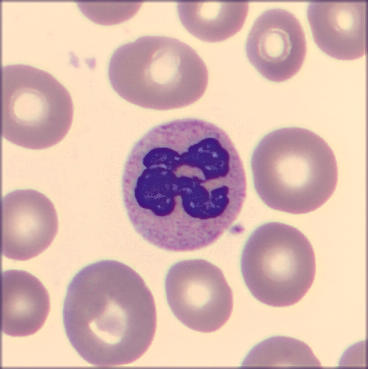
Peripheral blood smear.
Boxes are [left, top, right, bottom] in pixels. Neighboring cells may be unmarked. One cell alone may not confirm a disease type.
Neutrophil: [120, 118, 248, 253]